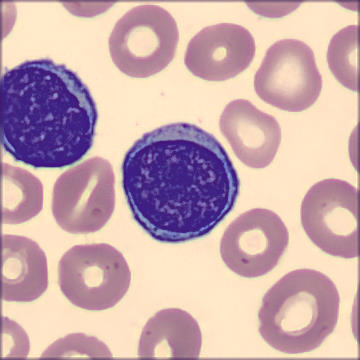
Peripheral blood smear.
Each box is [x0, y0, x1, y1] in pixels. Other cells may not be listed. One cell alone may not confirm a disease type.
[0, 55, 99, 169]: mantle cell lymphoma cell
[117, 123, 238, 246]: mantle cell lymphoma cell